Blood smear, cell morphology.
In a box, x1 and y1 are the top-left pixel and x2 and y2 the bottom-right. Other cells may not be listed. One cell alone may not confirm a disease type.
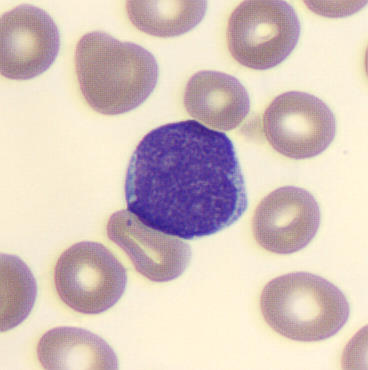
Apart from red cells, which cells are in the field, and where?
Undifferentiated blast: x1=115 y1=116 x2=251 y2=244